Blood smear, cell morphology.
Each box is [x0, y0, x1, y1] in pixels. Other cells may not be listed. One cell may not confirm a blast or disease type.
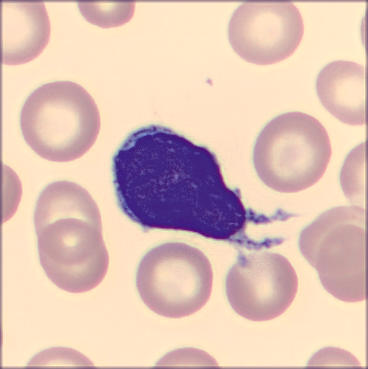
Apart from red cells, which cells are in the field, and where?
Sézary cell: [108, 120, 244, 240]